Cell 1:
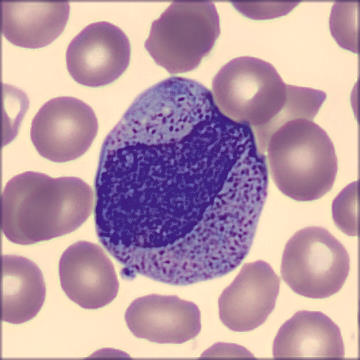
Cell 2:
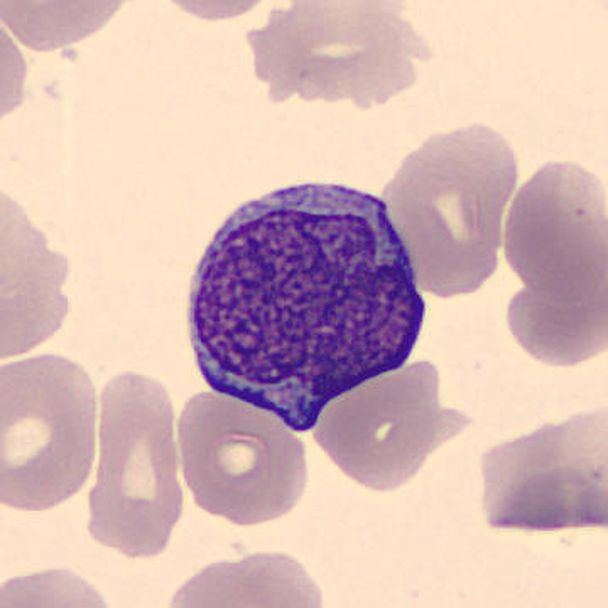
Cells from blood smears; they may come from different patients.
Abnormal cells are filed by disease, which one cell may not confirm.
Cell 1: acute promyelocytic leukemia (AML-M3) cell
Cell 2: myeloblast